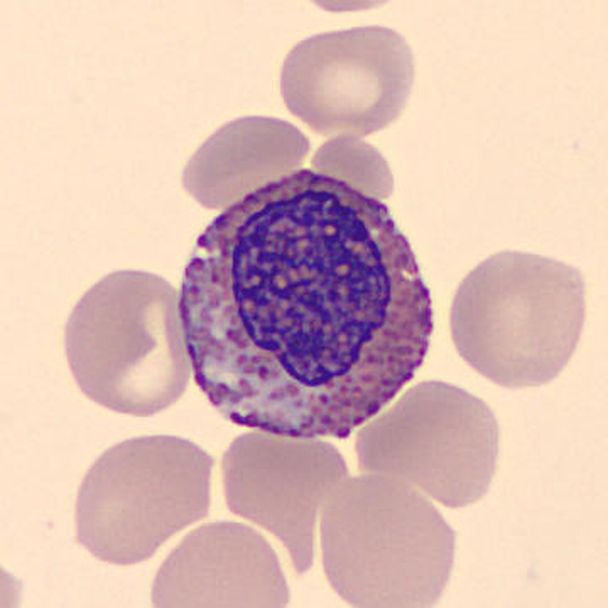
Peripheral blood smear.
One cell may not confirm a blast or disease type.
Eosinophil.